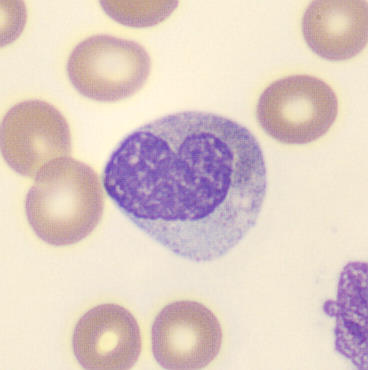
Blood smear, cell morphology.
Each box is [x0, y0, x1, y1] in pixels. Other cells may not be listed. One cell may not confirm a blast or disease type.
Metamyelocyte: [98, 103, 271, 263]